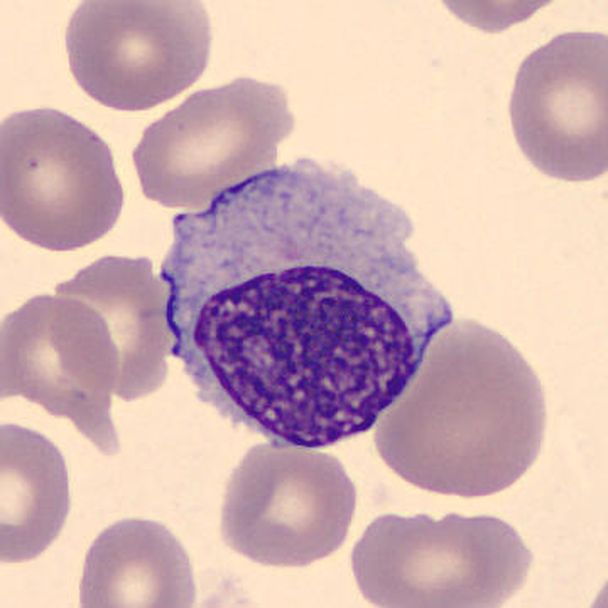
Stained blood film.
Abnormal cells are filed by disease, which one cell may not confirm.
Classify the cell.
This is a hyperbasophilic/activated lymphocyte.